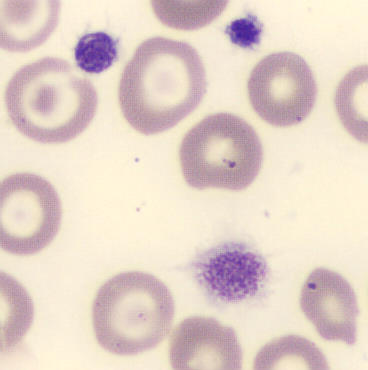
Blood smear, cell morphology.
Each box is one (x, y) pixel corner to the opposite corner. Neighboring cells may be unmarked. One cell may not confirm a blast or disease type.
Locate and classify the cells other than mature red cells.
Giant platelet: (190, 239) to (271, 307)